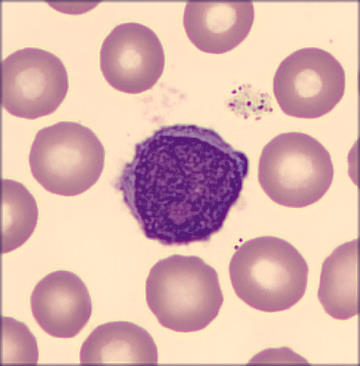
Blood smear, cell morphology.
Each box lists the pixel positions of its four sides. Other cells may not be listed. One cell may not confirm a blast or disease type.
left=117, top=122, right=250, bottom=248: mantle cell lymphoma cell